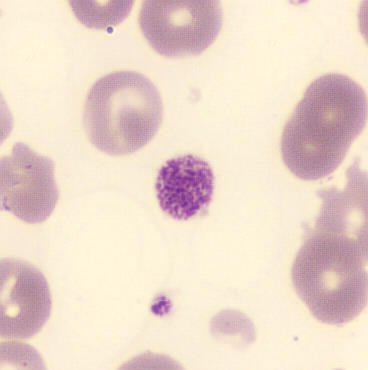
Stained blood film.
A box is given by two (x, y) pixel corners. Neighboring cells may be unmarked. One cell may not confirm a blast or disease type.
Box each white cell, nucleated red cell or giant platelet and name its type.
Giant platelet: (146, 145)-(243, 227)